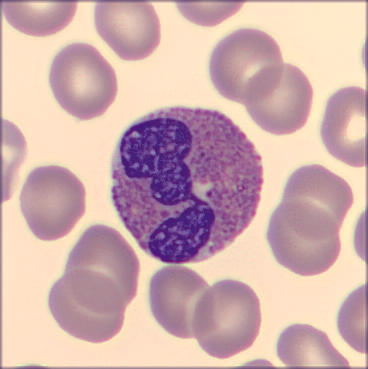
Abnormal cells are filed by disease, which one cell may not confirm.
Stained blood film.
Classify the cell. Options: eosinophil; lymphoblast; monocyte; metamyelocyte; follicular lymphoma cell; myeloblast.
Eosinophil.